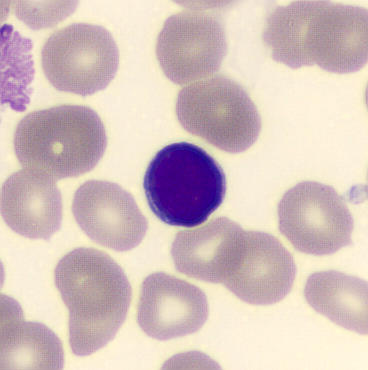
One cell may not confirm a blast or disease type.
Stained blood film.
This is a chronic lymphocytic leukemia cell.